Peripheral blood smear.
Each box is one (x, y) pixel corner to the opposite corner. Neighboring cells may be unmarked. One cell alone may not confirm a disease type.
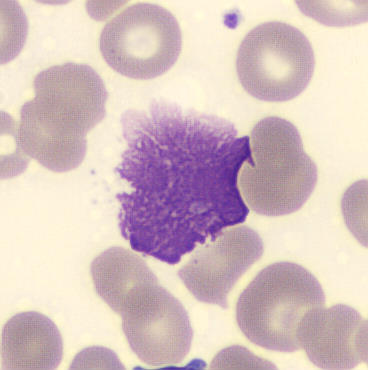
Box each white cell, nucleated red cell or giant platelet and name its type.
Lysed cell: (111, 101) to (249, 265)